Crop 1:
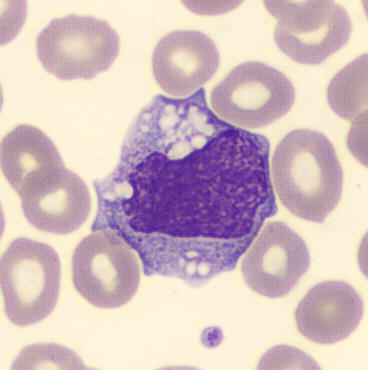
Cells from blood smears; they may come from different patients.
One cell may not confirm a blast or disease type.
Monocyte.
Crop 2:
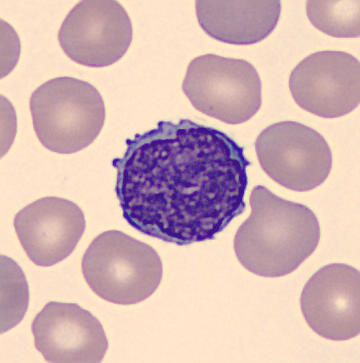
Mantle cell lymphoma cell.
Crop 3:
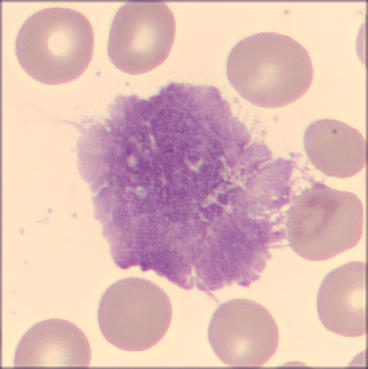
Lysed cell.
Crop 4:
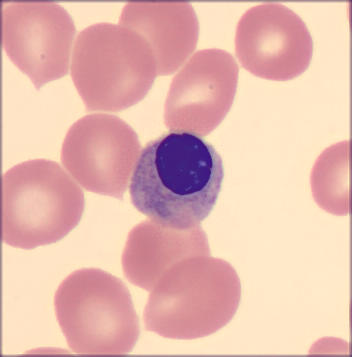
Erythroblast.
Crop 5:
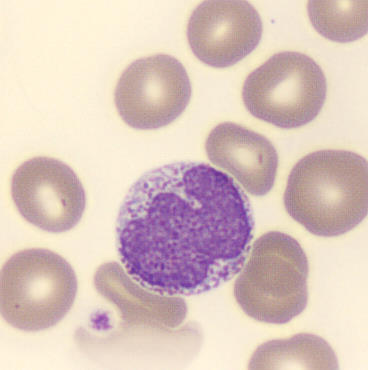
Basophil.
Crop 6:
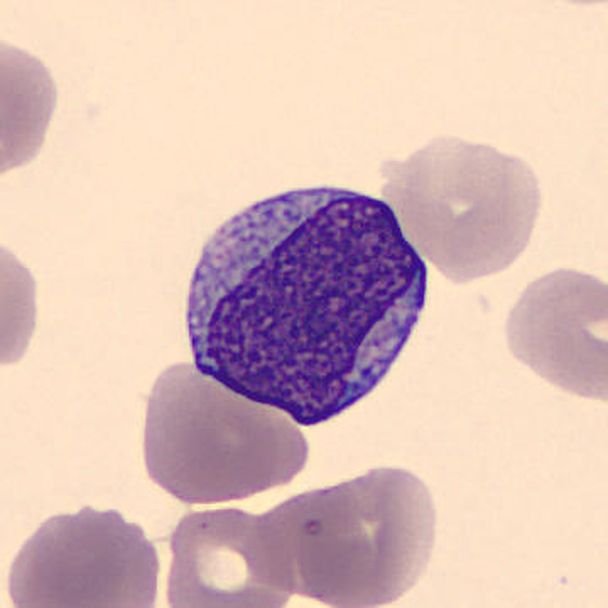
Myeloblast.